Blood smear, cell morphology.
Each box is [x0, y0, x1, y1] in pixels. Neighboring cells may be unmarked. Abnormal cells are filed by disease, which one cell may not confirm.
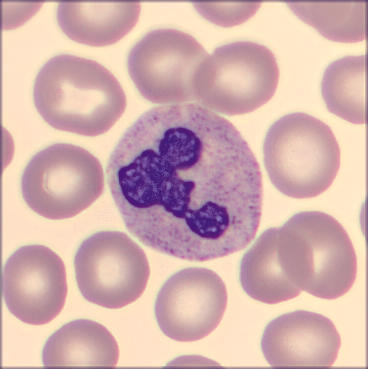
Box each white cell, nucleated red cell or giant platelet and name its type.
Neutrophil: [107, 101, 263, 260]